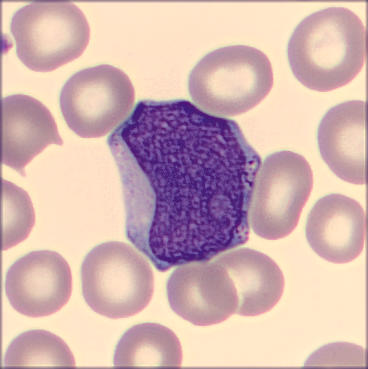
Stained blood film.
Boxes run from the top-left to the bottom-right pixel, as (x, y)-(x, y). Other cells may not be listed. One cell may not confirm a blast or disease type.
(105, 97)-(260, 275): myeloblast